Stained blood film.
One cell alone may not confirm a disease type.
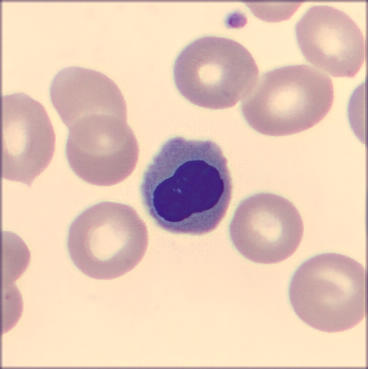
Cell type: erythroblast.